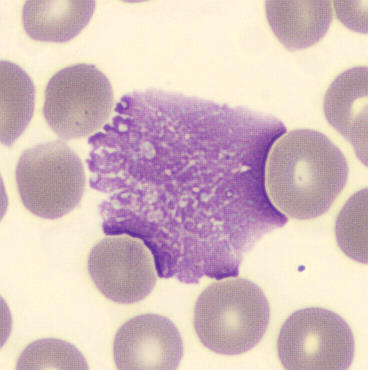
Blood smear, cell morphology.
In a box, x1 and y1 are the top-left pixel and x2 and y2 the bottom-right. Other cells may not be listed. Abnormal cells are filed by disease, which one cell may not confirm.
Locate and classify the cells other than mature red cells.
Lysed cell: x1=87 y1=87 x2=286 y2=287